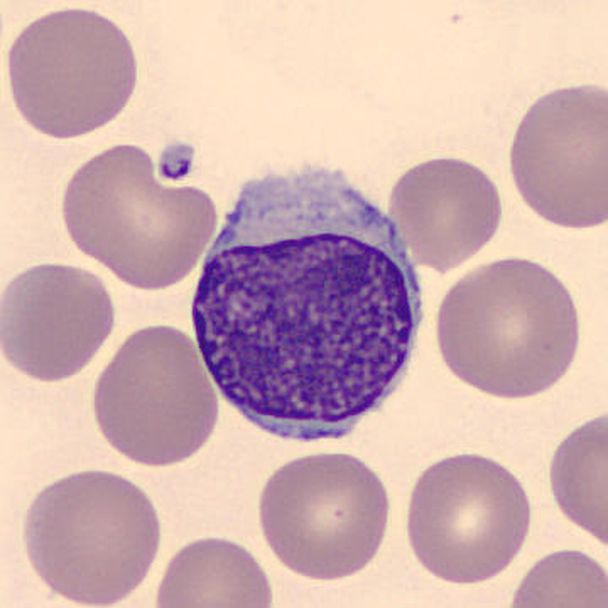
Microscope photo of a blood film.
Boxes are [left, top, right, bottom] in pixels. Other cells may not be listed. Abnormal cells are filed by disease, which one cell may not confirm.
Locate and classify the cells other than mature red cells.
Marginal zone lymphoma cell: [190, 169, 425, 444]